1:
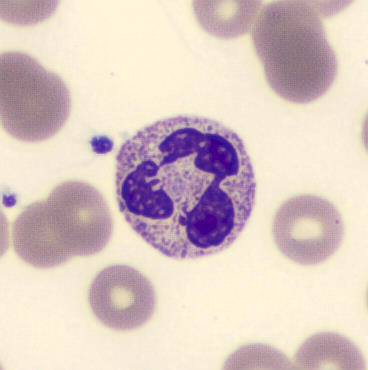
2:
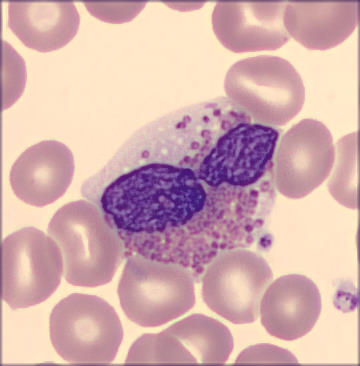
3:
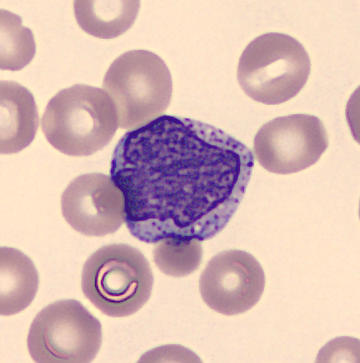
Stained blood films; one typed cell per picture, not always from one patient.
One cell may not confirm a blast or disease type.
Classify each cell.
1: neutrophil
2: eosinophil
3: large granular lymphocyte